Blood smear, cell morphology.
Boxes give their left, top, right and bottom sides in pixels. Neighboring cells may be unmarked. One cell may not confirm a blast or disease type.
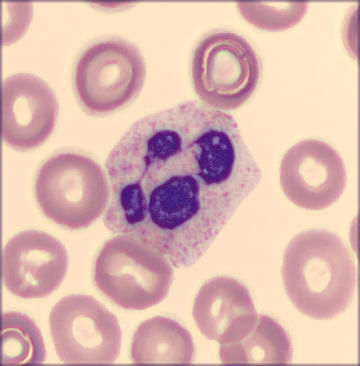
left=101, top=101, right=259, bottom=270: neutrophil